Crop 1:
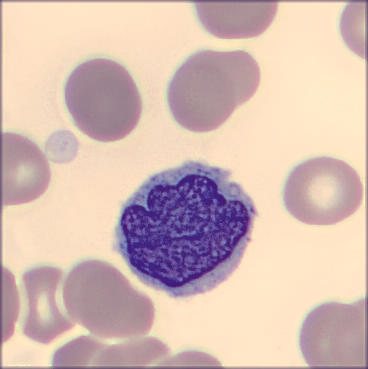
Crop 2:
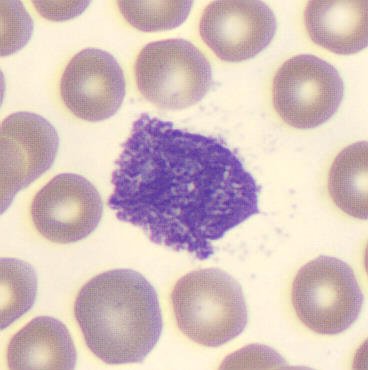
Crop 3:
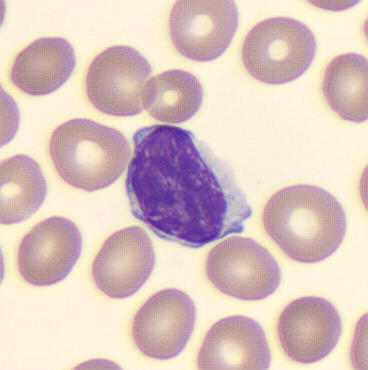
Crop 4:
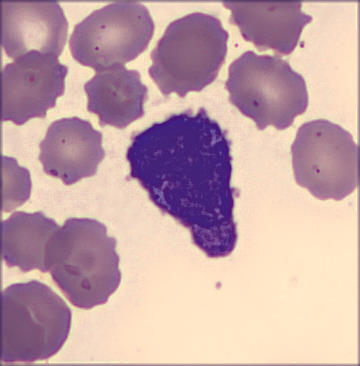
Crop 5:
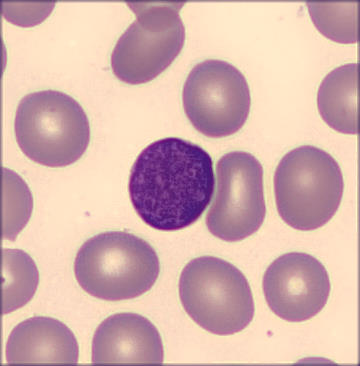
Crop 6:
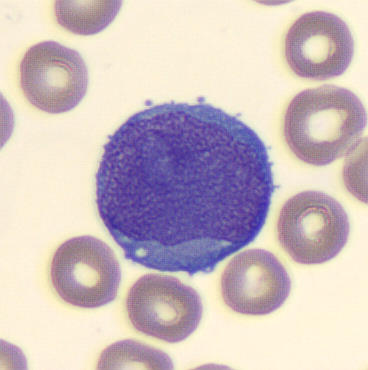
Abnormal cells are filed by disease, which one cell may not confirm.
Cells from blood smears; they may come from different patients.
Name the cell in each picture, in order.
Crop 1: monocyte
Crop 2: lysed cell
Crop 3: chronic lymphocytic leukemia cell
Crop 4: acute promyelocytic leukemia (AML-M3) cell
Crop 5: follicular lymphoma cell
Crop 6: monoblast